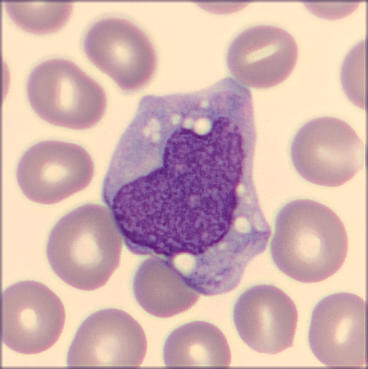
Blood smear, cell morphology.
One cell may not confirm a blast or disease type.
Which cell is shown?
This is a monocyte.